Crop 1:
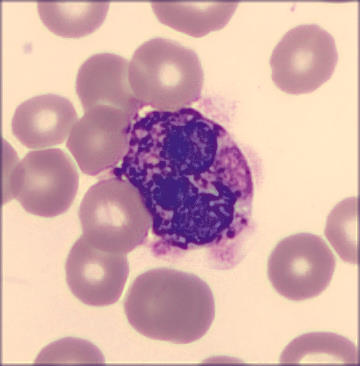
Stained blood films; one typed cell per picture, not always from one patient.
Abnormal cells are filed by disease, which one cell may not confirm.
Basophil.
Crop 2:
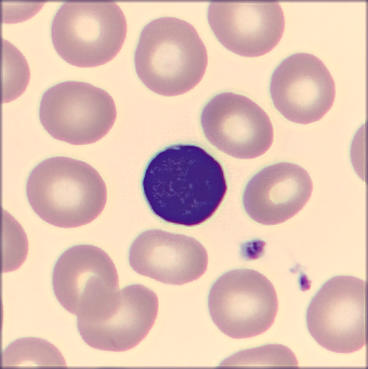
Chronic lymphocytic leukemia cell.